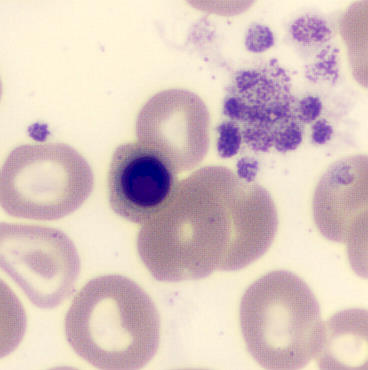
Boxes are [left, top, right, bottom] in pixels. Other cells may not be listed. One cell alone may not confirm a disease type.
Blood smear, cell morphology.
Erythroblast: [106, 151, 174, 221]